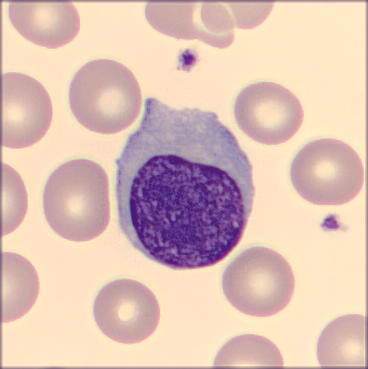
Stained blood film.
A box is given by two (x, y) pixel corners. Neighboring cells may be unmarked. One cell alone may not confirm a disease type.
(112, 101)-(255, 271): chronic lymphocytic leukemia cell